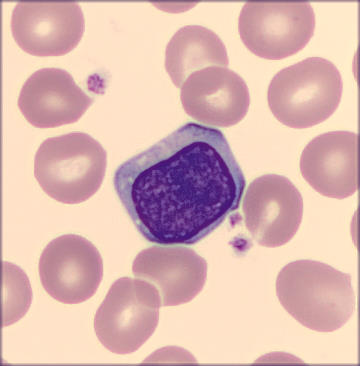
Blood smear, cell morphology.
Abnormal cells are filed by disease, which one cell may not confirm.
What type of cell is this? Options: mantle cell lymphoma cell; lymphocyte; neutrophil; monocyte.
Lymphocyte.